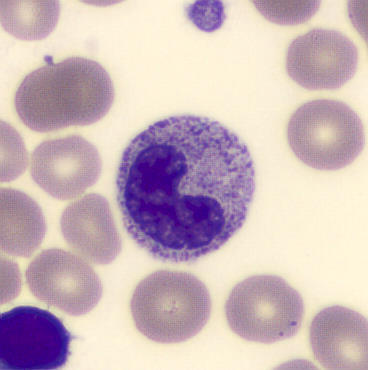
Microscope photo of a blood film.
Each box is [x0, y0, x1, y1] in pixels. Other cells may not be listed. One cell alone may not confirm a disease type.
Metamyelocyte: [113, 111, 260, 266]